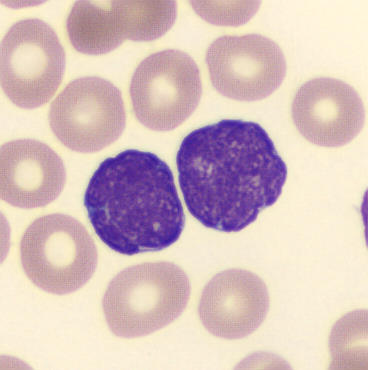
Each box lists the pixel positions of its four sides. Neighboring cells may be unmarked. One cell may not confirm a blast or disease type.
Stained blood film.
Mantle cell lymphoma cell: left=83, top=145, right=186, bottom=257
Mantle cell lymphoma cell: left=174, top=115, right=288, bottom=234